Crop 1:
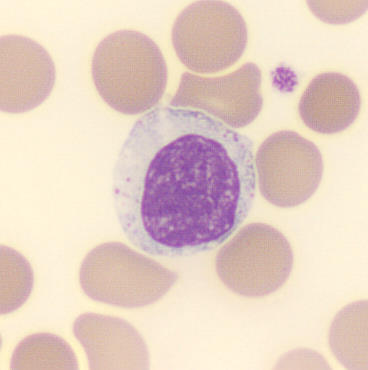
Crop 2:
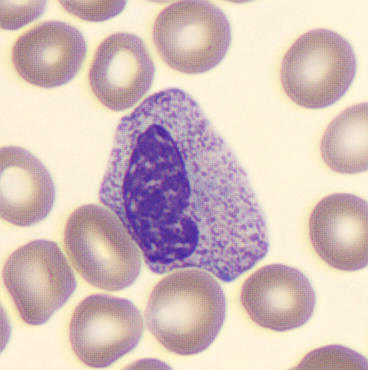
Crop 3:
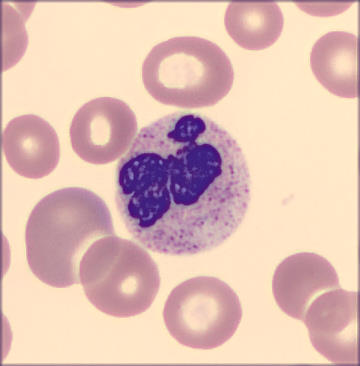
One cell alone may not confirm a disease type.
Cells from blood smears; they may come from different patients.
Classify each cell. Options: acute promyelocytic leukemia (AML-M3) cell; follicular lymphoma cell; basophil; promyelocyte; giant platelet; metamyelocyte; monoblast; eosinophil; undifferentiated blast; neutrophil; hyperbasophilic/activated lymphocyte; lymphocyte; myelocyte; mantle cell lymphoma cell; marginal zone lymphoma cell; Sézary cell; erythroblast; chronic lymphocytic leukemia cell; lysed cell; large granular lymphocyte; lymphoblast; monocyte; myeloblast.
Crop 1: large granular lymphocyte
Crop 2: metamyelocyte
Crop 3: neutrophil